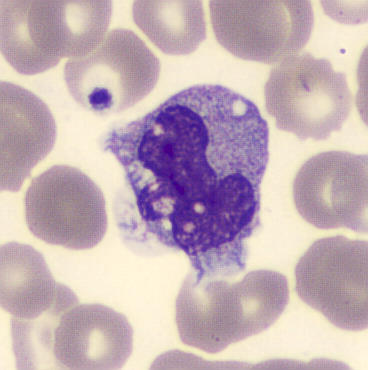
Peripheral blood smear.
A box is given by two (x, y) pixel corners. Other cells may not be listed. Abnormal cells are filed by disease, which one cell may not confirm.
(101, 82)-(273, 278): monocyte